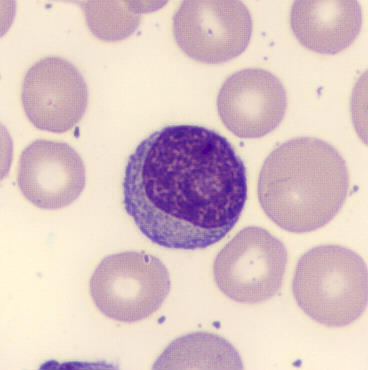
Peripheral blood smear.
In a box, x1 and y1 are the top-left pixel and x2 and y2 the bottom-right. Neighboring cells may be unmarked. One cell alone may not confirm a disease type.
x1=119 y1=121 x2=250 y2=252: lymphoblast